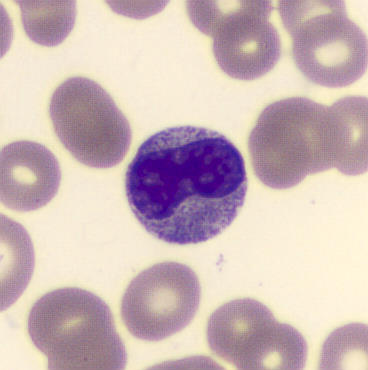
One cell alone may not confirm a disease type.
Stained blood film.
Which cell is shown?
Metamyelocyte.